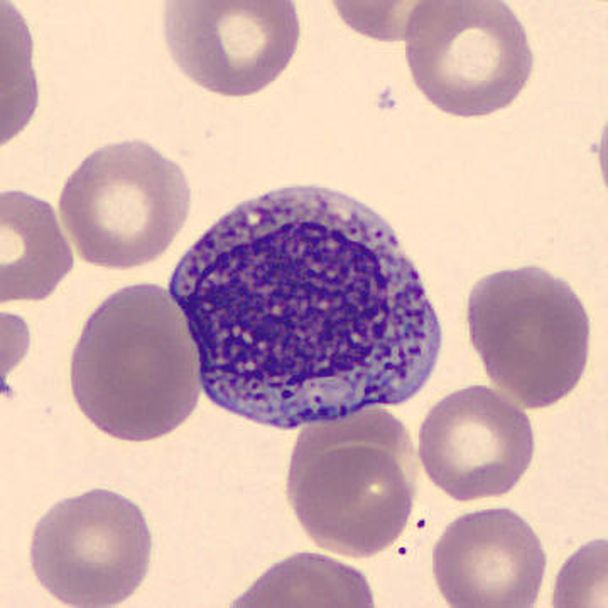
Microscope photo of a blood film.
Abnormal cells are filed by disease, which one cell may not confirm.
Classified as a myelocyte.